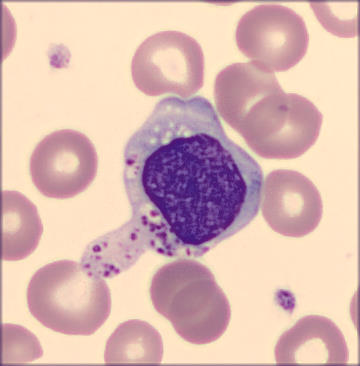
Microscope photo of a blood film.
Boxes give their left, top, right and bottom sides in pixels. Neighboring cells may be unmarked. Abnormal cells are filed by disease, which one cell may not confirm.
Large granular lymphocyte: left=119, top=96, right=262, bottom=259